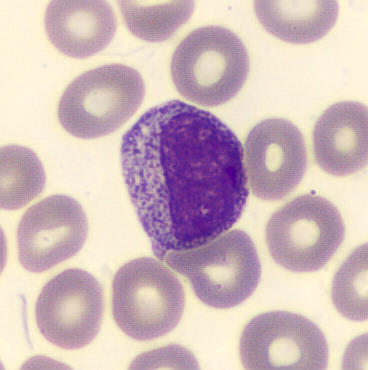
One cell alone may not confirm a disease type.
Stained blood film.
This is a myelocyte.